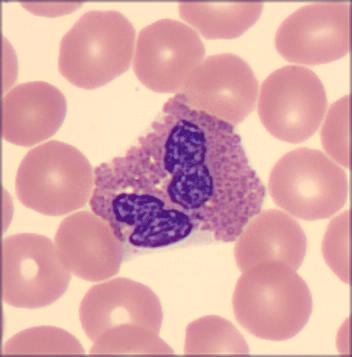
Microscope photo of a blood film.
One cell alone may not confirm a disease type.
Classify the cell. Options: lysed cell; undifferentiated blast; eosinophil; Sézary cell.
This is an eosinophil.